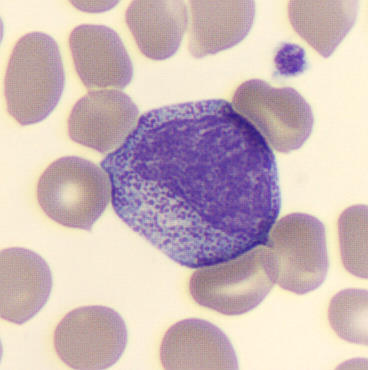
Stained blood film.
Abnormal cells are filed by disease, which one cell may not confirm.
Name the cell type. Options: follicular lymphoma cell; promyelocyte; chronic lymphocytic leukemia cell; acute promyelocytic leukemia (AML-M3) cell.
Promyelocyte.